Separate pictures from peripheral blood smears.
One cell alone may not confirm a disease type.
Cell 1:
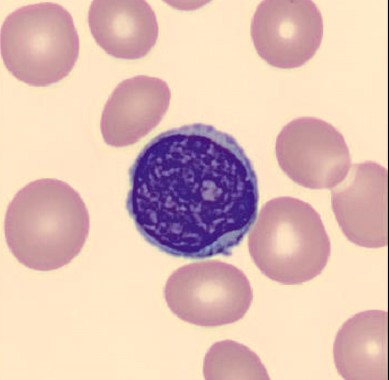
Mantle cell lymphoma cell.
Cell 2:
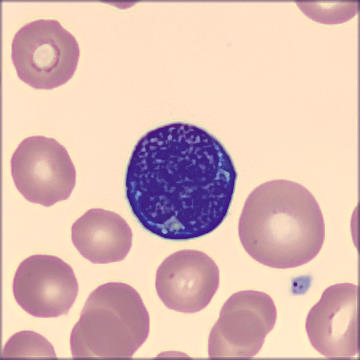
Lymphoblast.